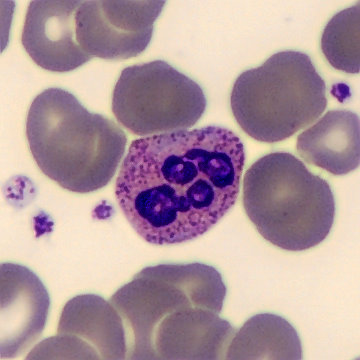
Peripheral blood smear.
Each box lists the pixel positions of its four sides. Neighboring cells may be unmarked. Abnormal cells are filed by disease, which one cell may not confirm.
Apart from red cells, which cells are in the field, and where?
Neutrophil: left=114, top=121, right=248, bottom=249